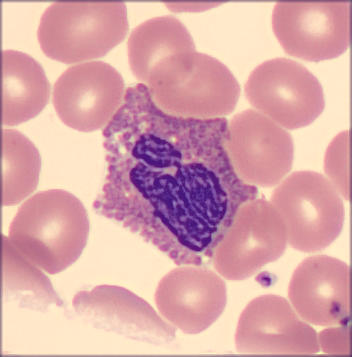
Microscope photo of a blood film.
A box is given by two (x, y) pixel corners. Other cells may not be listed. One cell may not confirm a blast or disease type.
(94, 82)-(249, 270): eosinophil